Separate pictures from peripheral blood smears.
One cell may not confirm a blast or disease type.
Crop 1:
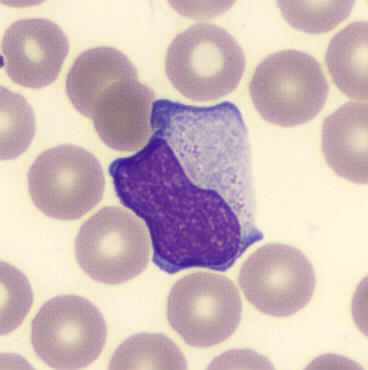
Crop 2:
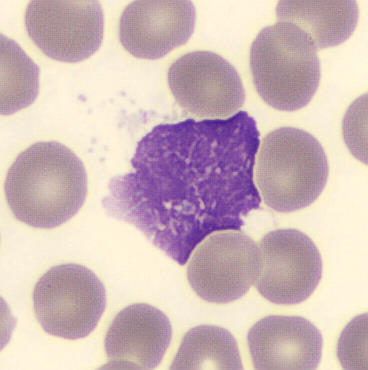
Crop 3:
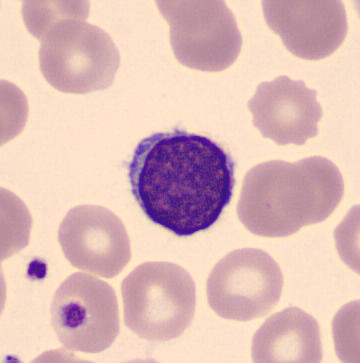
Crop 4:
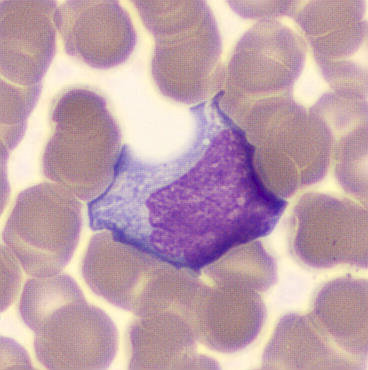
Crop 1: hyperbasophilic/activated lymphocyte
Crop 2: lysed cell
Crop 3: marginal zone lymphoma cell
Crop 4: hyperbasophilic/activated lymphocyte